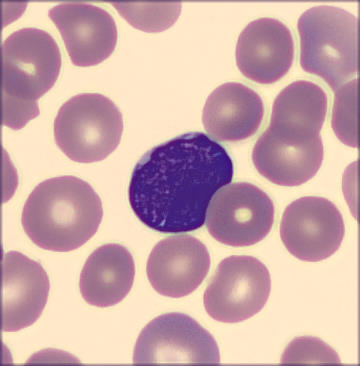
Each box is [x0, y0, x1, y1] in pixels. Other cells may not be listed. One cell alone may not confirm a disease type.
Peripheral blood smear.
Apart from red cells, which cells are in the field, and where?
Follicular lymphoma cell: [127, 130, 233, 233]